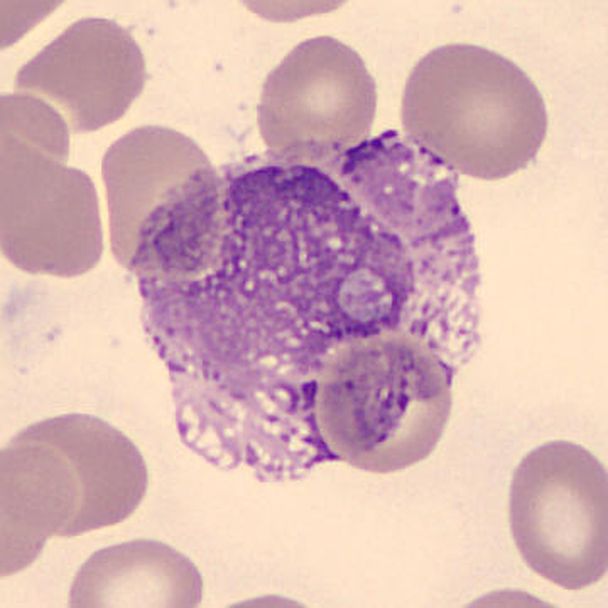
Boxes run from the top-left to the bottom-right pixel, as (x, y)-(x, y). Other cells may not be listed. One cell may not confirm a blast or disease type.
Blood smear, cell morphology.
Lysed cell: (137, 127)-(482, 486)